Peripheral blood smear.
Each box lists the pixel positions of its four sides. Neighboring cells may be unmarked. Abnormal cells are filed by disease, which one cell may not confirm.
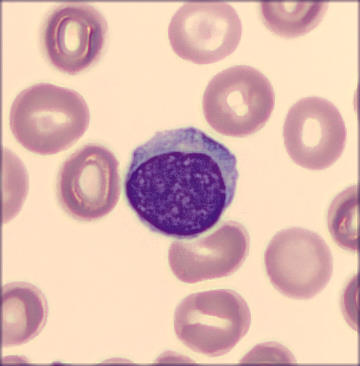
Lymphocyte: left=123, top=125, right=239, bottom=238